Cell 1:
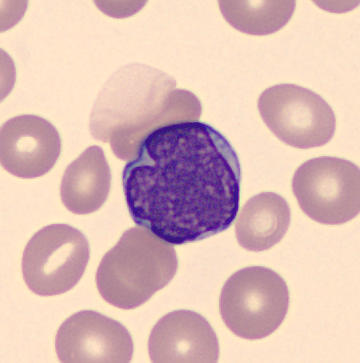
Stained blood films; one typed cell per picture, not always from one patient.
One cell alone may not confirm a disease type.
Lymphoblast.
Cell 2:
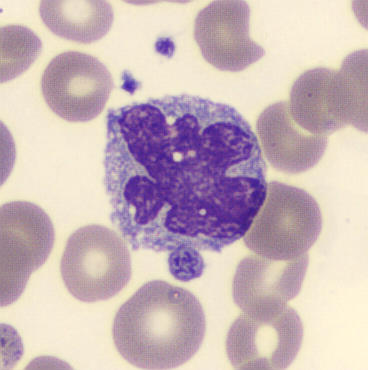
Monocyte.